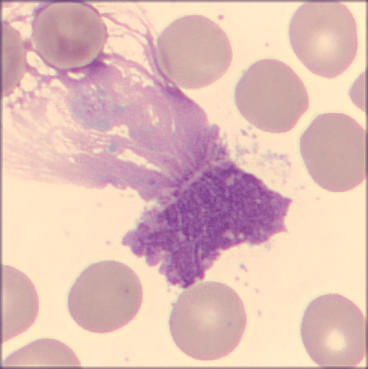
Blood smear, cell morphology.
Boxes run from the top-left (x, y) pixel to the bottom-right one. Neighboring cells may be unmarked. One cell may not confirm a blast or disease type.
Lysed cell: (34, 75) to (293, 280)